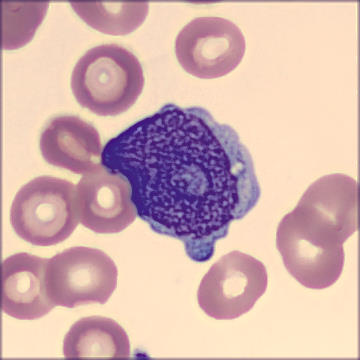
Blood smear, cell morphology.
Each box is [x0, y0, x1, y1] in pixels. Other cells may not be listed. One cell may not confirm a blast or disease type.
Undifferentiated blast: [101, 102, 259, 261]